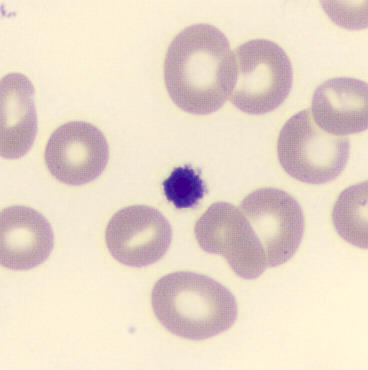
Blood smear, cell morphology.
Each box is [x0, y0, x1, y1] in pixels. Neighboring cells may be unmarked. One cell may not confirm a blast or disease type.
Giant platelet: [146, 154, 209, 207]